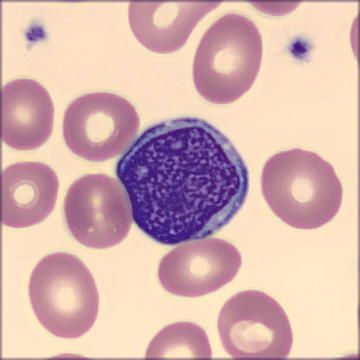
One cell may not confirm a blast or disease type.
Microscope photo of a blood film.
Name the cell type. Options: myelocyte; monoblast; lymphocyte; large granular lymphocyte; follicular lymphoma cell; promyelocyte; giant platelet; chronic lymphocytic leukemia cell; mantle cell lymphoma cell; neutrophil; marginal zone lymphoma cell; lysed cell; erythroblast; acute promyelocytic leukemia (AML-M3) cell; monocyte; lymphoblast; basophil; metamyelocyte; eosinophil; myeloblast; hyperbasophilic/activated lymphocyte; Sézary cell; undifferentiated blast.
This is an undifferentiated blast.